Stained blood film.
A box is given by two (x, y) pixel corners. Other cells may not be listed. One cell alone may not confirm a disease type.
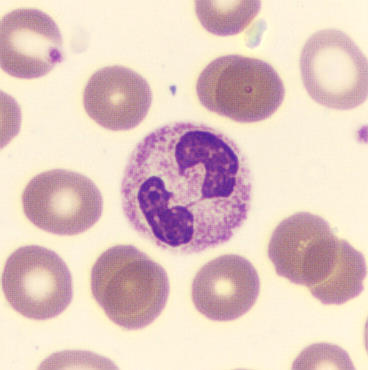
Neutrophil: (118, 117)-(257, 259)